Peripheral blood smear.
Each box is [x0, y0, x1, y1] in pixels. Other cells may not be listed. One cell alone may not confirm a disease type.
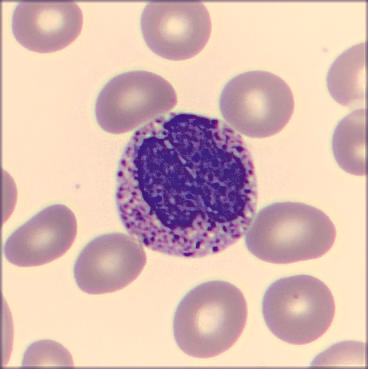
Basophil: [114, 108, 257, 258]